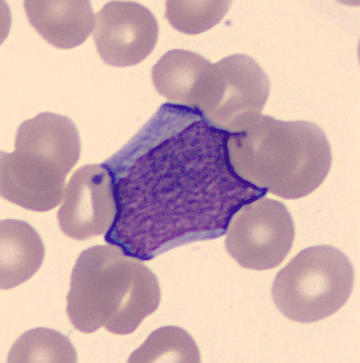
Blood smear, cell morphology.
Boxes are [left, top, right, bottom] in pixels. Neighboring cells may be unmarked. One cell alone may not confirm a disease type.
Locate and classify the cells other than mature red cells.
Hyperbasophilic/activated lymphocyte: [99, 100, 257, 261]